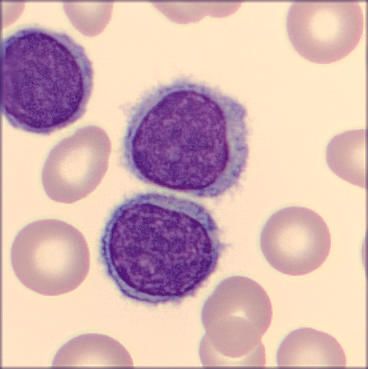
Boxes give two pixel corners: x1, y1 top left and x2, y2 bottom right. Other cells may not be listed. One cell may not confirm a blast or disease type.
Peripheral blood smear.
Marginal zone lymphoma cell: x1=97 y1=189 x2=223 y2=306
Marginal zone lymphoma cell: x1=120 y1=80 x2=253 y2=179